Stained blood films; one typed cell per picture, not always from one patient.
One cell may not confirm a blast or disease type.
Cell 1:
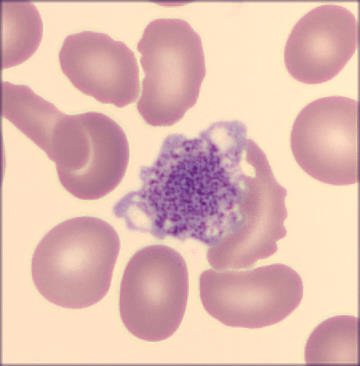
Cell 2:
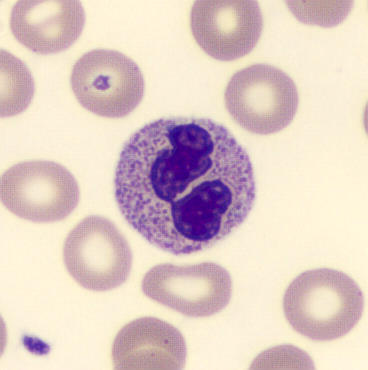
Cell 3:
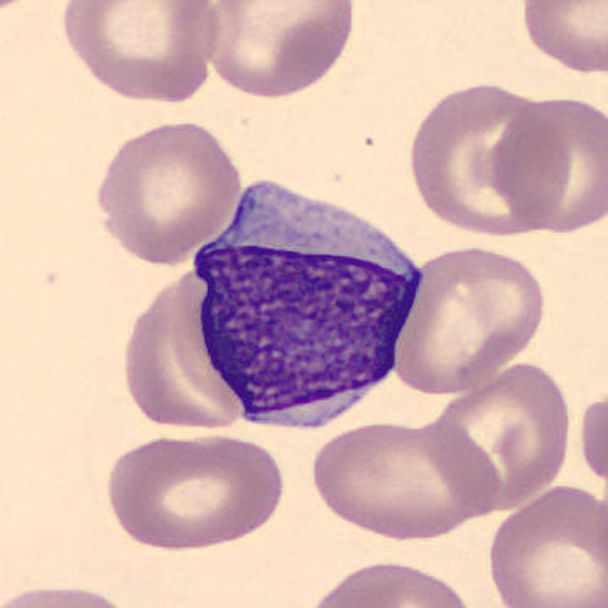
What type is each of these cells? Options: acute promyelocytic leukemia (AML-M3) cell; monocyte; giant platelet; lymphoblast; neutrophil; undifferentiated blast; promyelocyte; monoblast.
Cell 1: giant platelet
Cell 2: neutrophil
Cell 3: undifferentiated blast